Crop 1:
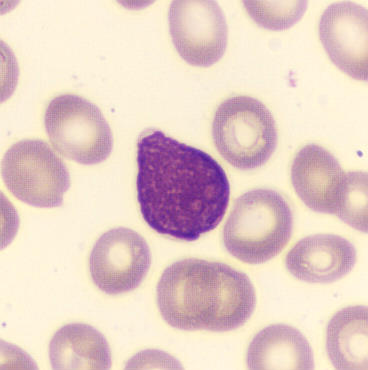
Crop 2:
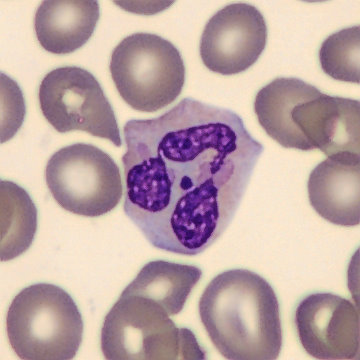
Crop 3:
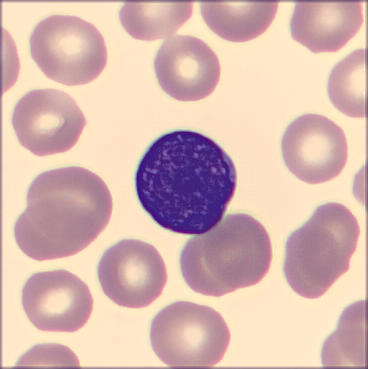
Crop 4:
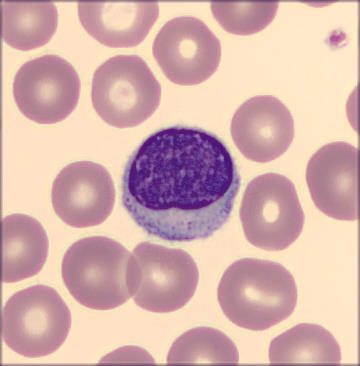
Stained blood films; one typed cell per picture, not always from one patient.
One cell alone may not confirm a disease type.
Crop 1: lymphoblast
Crop 2: neutrophil
Crop 3: lymphoblast
Crop 4: lymphocyte